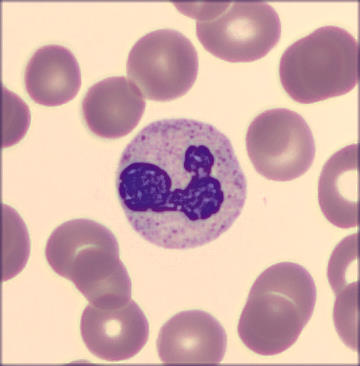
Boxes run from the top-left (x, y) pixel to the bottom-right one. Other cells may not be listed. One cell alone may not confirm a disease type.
Microscope photo of a blood film.
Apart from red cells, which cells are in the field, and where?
Neutrophil: (114, 116) to (249, 252)